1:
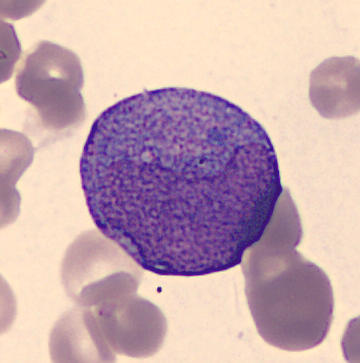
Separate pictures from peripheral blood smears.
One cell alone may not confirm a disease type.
Promyelocyte.
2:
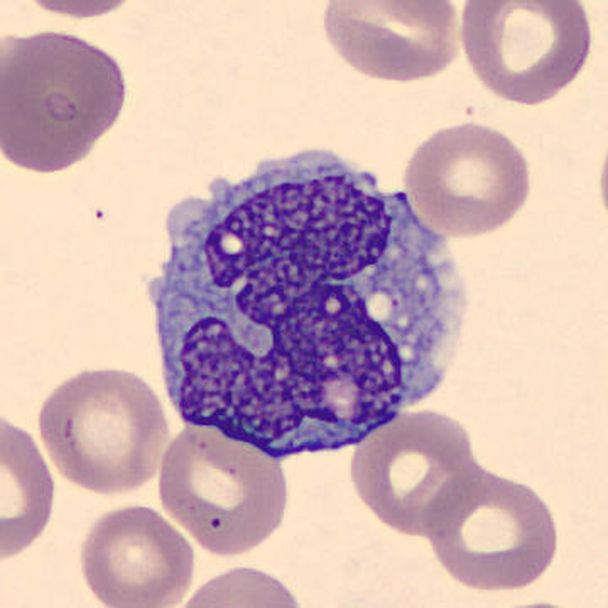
Monocyte.
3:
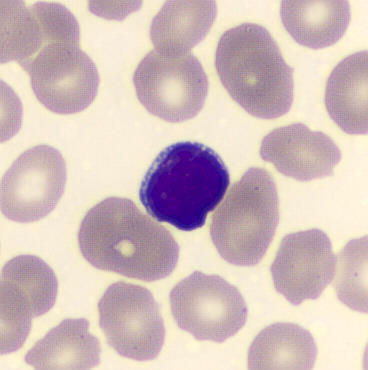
Chronic lymphocytic leukemia cell.
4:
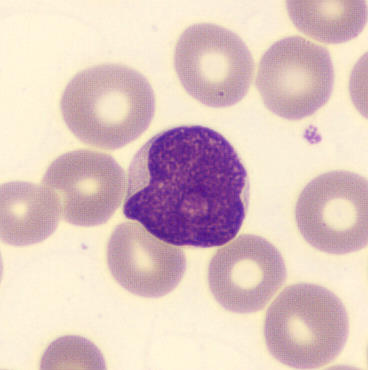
Myeloblast.
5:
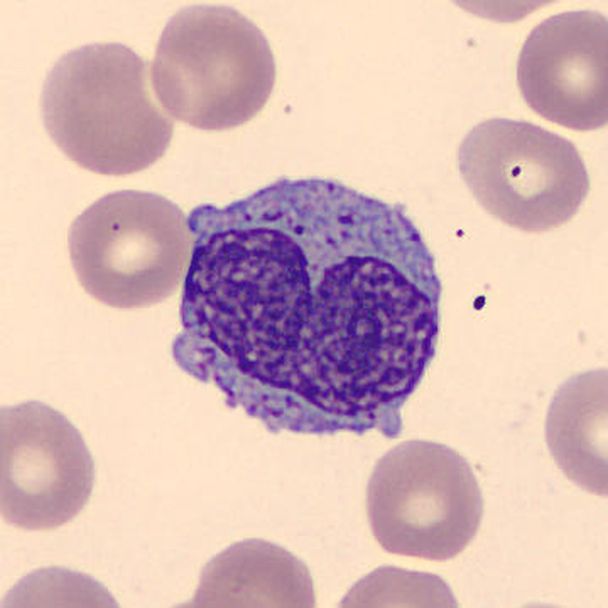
Monoblast.
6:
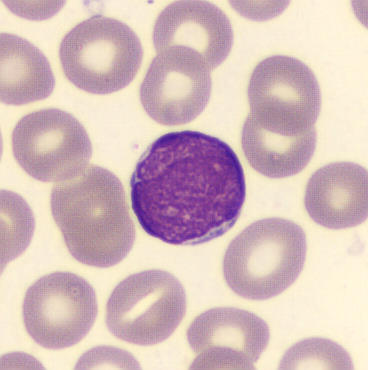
Mantle cell lymphoma cell.